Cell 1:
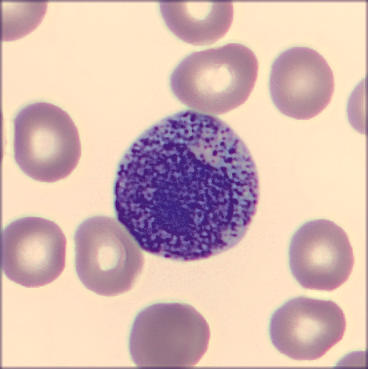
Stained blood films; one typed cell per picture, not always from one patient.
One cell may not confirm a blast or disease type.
Myelocyte.
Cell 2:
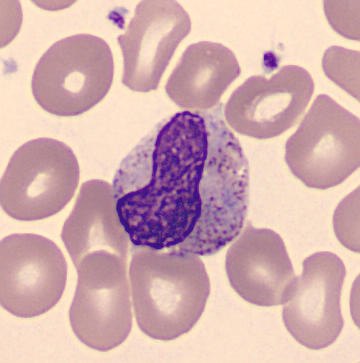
Metamyelocyte.
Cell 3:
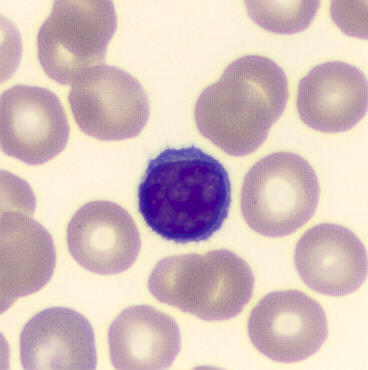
Marginal zone lymphoma cell.